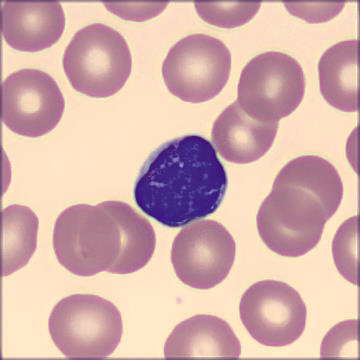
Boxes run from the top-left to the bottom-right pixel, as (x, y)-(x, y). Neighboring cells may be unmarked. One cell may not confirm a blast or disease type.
Stained blood film.
(132, 132)-(229, 228): chronic lymphocytic leukemia cell